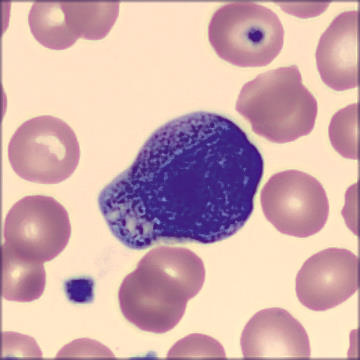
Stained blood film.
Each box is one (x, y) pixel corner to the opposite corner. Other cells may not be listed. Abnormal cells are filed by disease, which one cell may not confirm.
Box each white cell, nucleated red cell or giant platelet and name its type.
Promyelocyte: (96, 109) to (266, 251)